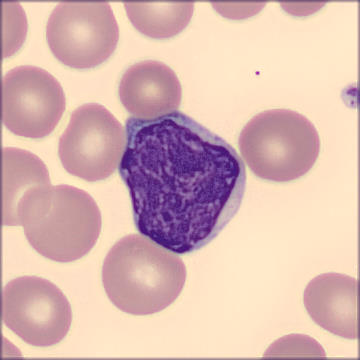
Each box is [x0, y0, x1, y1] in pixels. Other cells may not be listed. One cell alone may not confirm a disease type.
Microscope photo of a blood film.
Mantle cell lymphoma cell: [119, 109, 246, 255]